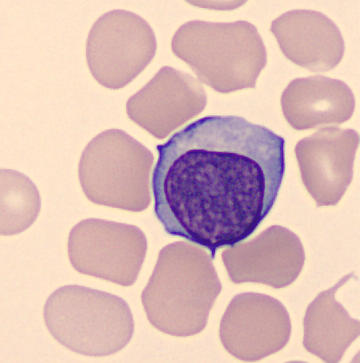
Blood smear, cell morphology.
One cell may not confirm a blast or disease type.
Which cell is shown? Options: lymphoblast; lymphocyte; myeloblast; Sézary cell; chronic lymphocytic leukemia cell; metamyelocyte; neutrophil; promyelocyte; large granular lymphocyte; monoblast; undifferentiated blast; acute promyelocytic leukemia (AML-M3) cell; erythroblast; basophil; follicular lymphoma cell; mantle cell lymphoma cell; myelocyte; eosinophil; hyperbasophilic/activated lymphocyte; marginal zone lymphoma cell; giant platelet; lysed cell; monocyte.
The cell is a hyperbasophilic/activated lymphocyte.